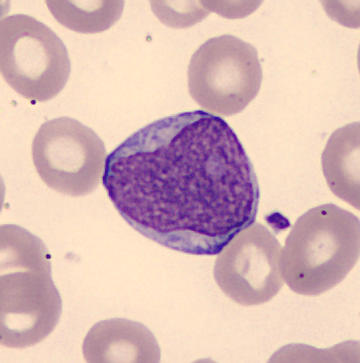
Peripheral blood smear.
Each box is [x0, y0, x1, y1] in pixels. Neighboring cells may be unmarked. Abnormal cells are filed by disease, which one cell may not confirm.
Mantle cell lymphoma cell: [101, 108, 260, 256]